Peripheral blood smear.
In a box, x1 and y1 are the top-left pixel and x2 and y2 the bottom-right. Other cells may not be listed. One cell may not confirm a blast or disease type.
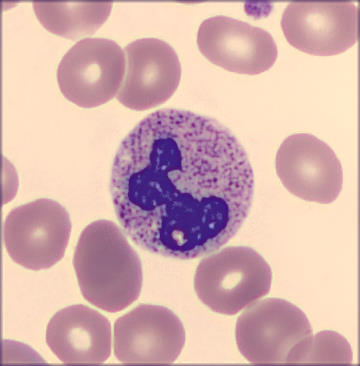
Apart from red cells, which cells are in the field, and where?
Neutrophil: x1=108 y1=107 x2=255 y2=262